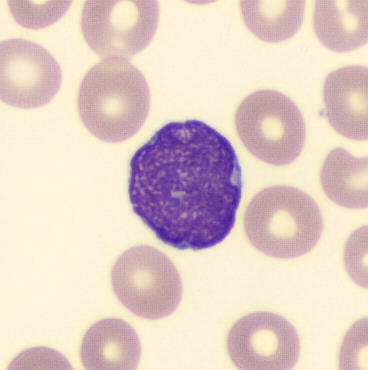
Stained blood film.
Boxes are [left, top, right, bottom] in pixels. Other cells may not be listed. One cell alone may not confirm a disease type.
Mantle cell lymphoma cell: [125, 118, 245, 251]